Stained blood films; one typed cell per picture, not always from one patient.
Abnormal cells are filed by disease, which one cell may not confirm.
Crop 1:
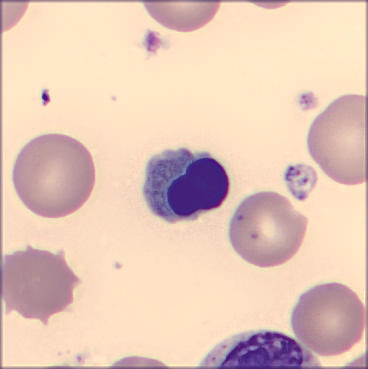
Erythroblast.
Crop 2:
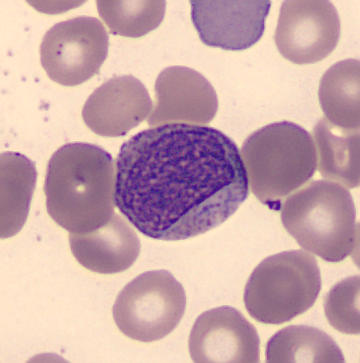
Myelocyte.
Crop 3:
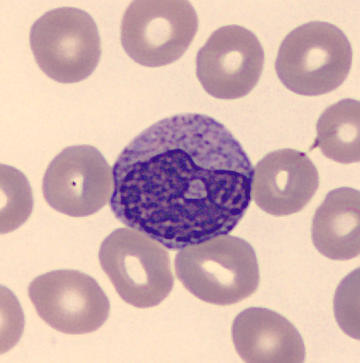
Metamyelocyte.
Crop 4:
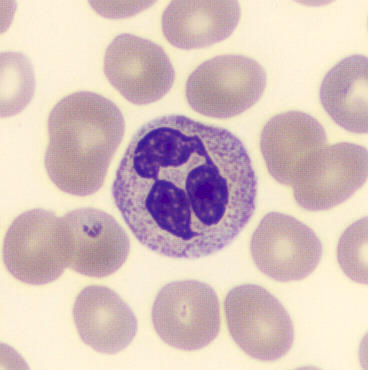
Neutrophil.
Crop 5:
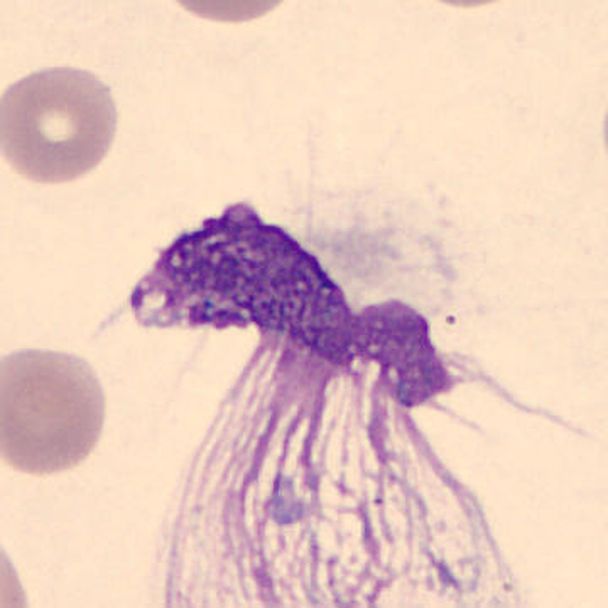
Lysed cell.
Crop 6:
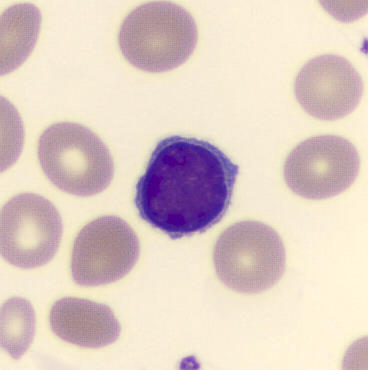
Lymphocyte.